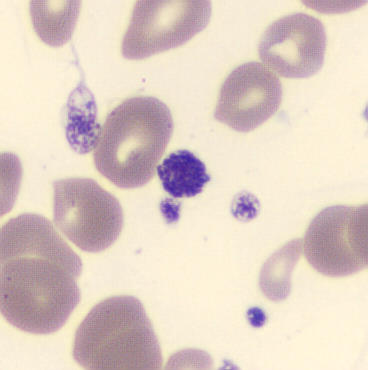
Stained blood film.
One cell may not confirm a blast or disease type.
Classified as a giant platelet.